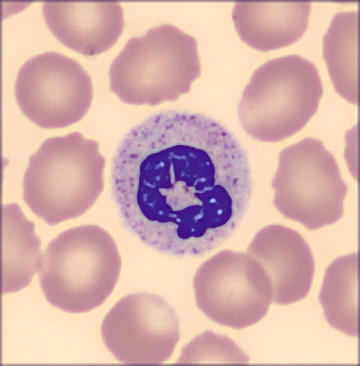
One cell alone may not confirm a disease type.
Stained blood film.
Neutrophil.